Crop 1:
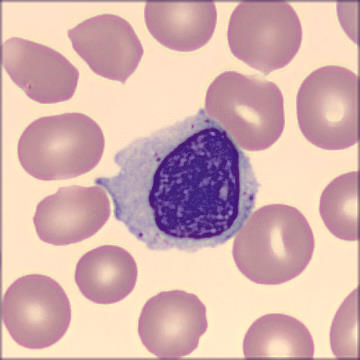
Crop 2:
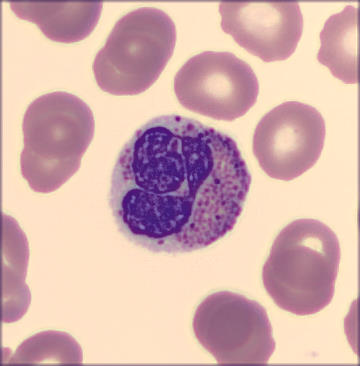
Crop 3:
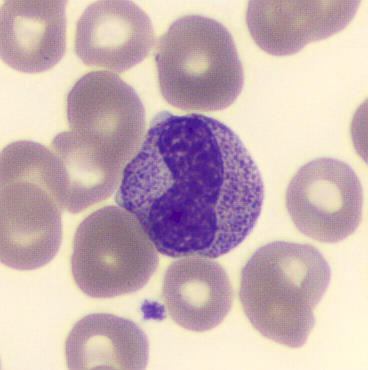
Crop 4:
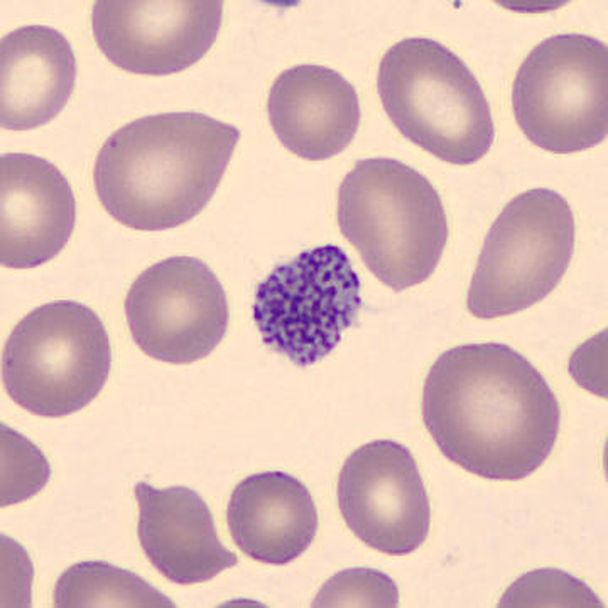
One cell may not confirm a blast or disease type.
Separate pictures from peripheral blood smears.
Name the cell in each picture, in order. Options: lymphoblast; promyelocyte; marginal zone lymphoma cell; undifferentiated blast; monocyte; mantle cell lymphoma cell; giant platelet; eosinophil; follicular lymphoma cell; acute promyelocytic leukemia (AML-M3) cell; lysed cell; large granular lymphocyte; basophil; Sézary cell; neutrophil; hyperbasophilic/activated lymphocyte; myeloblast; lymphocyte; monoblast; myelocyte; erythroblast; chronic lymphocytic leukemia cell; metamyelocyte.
Crop 1: large granular lymphocyte
Crop 2: eosinophil
Crop 3: metamyelocyte
Crop 4: giant platelet